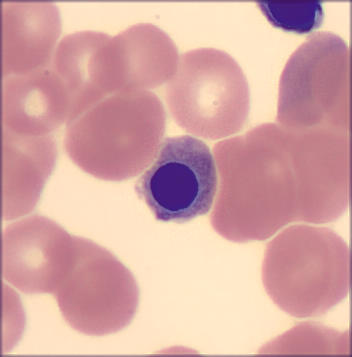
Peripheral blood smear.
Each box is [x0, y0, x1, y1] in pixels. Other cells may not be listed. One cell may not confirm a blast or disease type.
Erythroblast: [138, 136, 218, 223]